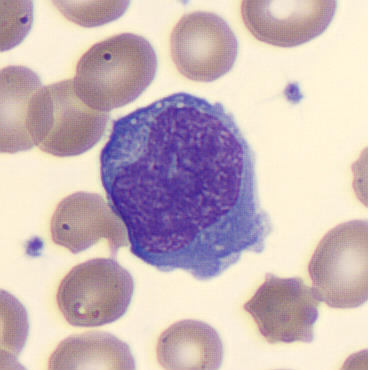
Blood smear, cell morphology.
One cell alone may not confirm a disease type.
This is a hyperbasophilic/activated lymphocyte.